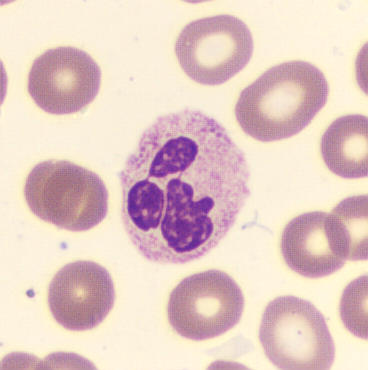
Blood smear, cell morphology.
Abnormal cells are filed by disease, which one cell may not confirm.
Neutrophil.